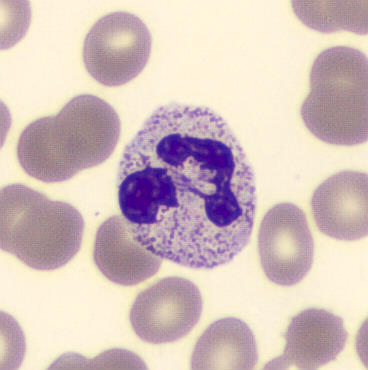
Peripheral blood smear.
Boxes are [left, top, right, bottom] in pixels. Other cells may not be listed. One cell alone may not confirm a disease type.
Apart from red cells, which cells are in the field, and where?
Neutrophil: [115, 102, 260, 271]